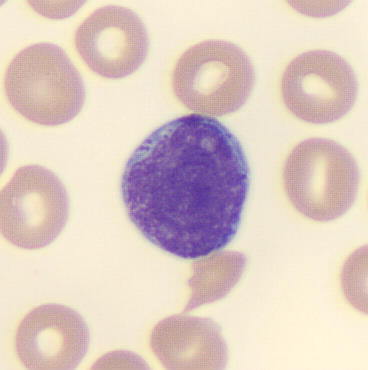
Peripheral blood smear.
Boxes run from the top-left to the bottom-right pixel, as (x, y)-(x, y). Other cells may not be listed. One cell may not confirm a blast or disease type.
(116, 109)-(258, 264): lymphoblast